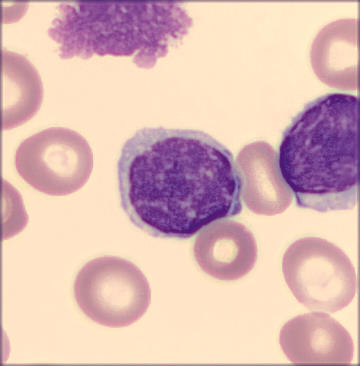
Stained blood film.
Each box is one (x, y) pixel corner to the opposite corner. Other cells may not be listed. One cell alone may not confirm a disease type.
Lysed cell: (0, 0) to (103, 57)
Lysed cell: (46, 0) to (193, 67)
Chronic lymphocytic leukemia cell: (114, 123) to (241, 241)
Chronic lymphocytic leukemia cell: (275, 91) to (359, 213)
4 cells are marked: lysed cell (2) and chronic lymphocytic leukemia cell (2).